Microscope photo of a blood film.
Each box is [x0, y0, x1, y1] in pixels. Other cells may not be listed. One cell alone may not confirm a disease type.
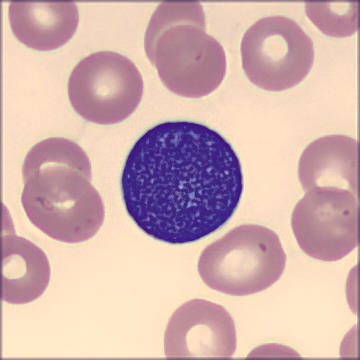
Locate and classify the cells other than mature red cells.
Undifferentiated blast: [119, 117, 246, 245]